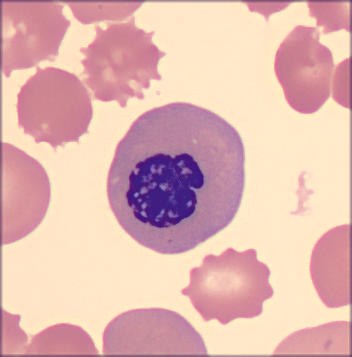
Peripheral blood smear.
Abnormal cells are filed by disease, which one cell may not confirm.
The cell is an erythroblast.